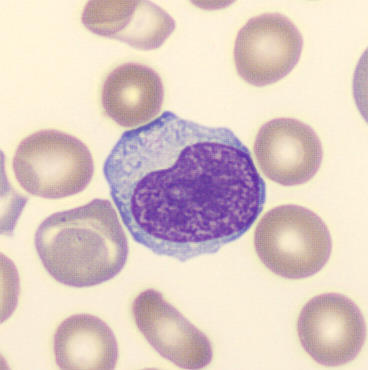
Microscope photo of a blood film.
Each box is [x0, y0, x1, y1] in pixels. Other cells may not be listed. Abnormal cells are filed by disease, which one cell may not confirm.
[101, 109, 268, 263]: hyperbasophilic/activated lymphocyte